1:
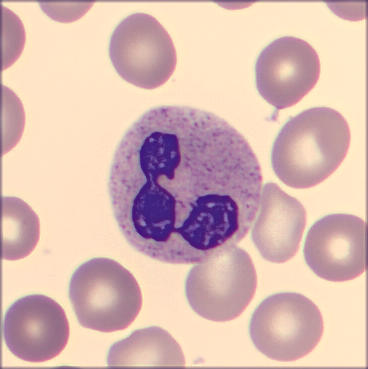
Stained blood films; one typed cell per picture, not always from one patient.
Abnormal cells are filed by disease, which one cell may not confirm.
Neutrophil.
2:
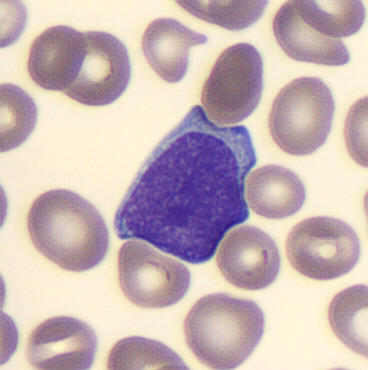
Undifferentiated blast.